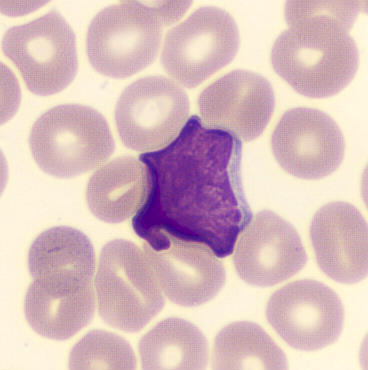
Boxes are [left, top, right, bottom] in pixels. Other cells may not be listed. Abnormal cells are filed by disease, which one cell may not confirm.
Microscope photo of a blood film.
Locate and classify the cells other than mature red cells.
Follicular lymphoma cell: [133, 118, 253, 260]